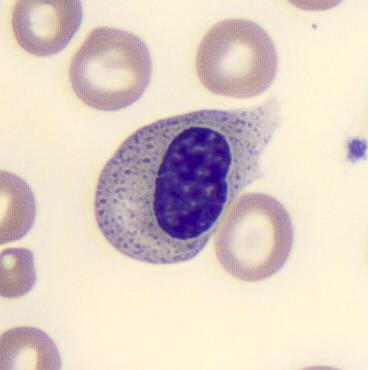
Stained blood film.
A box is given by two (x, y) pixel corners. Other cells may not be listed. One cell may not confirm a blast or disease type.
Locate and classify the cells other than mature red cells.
Erythroblast: (91, 106)-(273, 269)